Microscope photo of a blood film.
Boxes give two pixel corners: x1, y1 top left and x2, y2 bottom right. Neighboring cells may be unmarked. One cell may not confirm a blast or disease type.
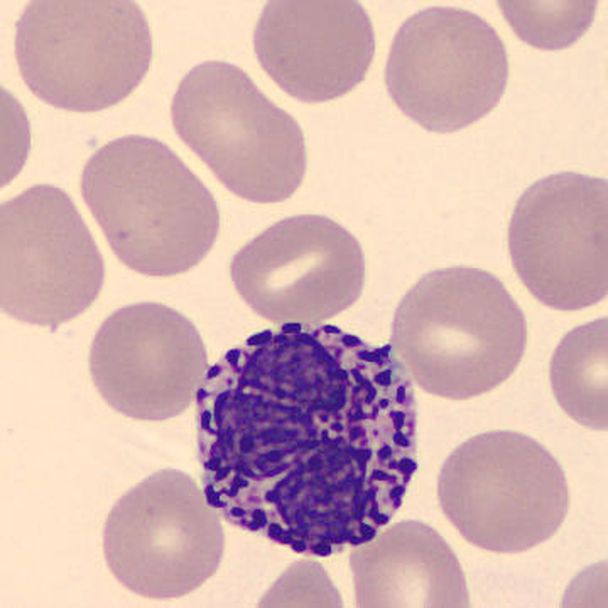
Basophil: x1=190 y1=318 x2=421 y2=560